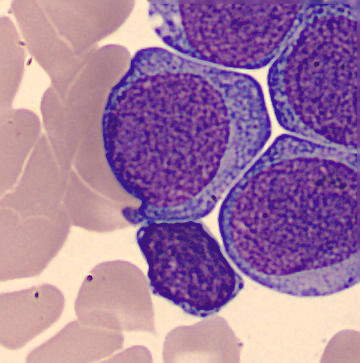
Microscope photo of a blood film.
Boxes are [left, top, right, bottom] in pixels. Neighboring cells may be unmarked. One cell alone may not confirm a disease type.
[102, 27, 293, 261]: monoblast
[217, 133, 359, 299]: monoblast